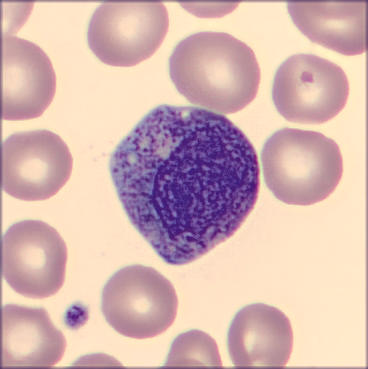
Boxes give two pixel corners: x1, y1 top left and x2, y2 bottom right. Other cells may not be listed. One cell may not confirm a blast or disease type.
Microscope photo of a blood film.
Myelocyte: x1=107 y1=101 x2=259 y2=265